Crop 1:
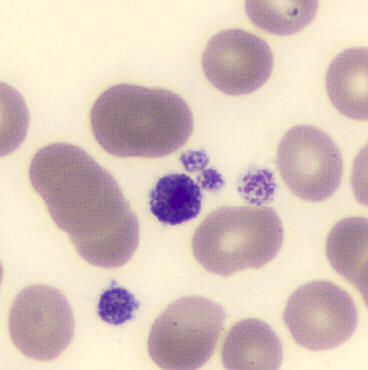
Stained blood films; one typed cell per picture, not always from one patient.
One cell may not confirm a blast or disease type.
Giant platelet.
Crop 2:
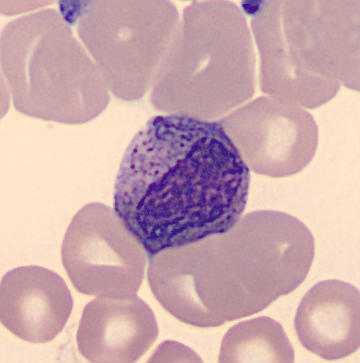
Myelocyte.
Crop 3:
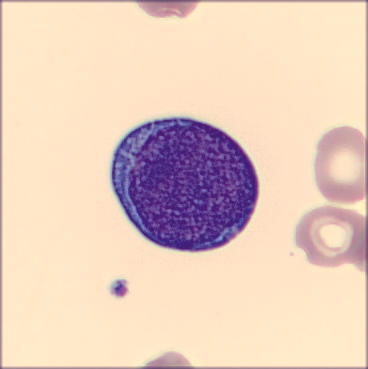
Lymphoblast.